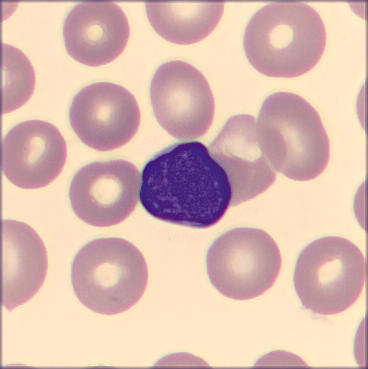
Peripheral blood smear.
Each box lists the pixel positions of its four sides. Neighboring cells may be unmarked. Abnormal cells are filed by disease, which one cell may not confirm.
left=136, top=139, right=232, bottom=228: follicular lymphoma cell